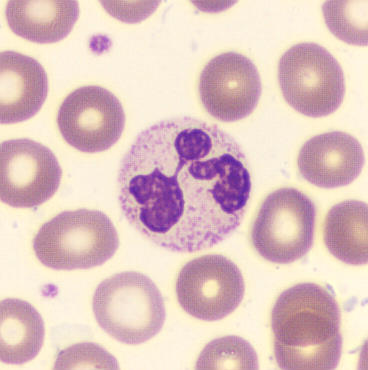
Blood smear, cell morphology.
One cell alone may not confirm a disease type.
Cell type: neutrophil.